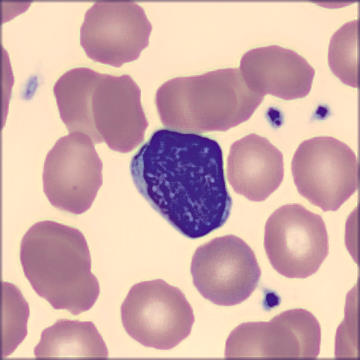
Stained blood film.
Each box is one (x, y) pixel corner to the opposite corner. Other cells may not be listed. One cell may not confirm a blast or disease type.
Chronic lymphocytic leukemia cell: (130, 128) to (232, 239)